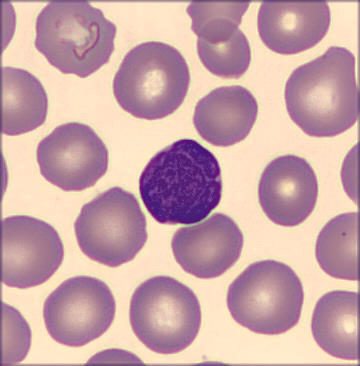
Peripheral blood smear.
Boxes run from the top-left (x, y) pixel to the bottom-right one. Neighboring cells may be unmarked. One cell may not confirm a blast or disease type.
(137, 135) to (222, 224): follicular lymphoma cell